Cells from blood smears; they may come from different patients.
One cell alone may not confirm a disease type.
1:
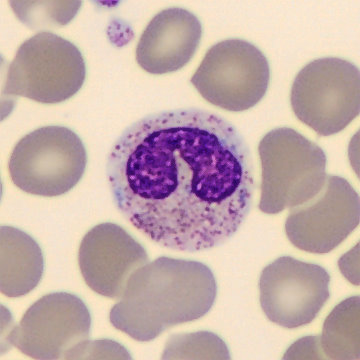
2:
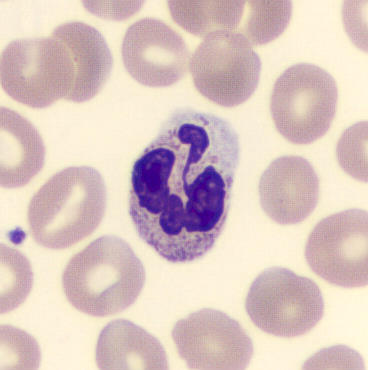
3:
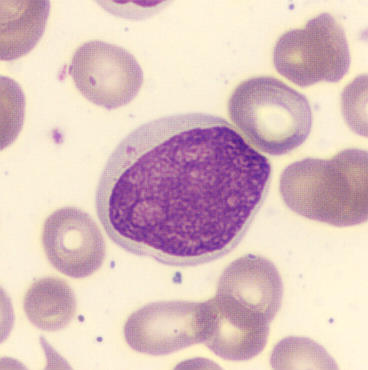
1: neutrophil
2: neutrophil
3: lymphoblast